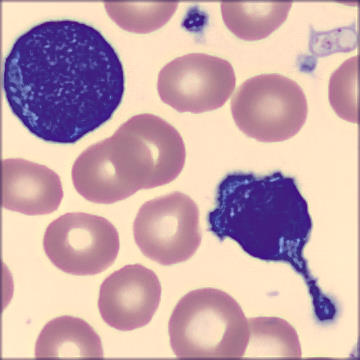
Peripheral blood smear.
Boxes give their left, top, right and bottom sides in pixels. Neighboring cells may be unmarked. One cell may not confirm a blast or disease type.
Undifferentiated blast: left=4, top=17, right=125, bottom=144
Undifferentiated blast: left=192, top=152, right=353, bottom=308